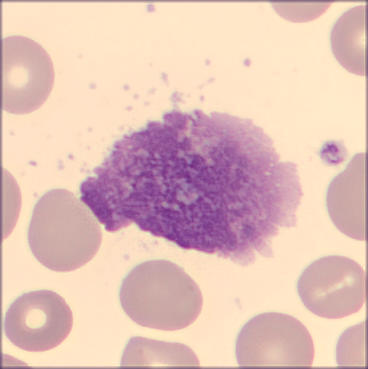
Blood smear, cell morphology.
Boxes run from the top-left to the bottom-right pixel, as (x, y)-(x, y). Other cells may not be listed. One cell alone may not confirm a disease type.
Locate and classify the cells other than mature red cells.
Lysed cell: (82, 109)-(296, 264)